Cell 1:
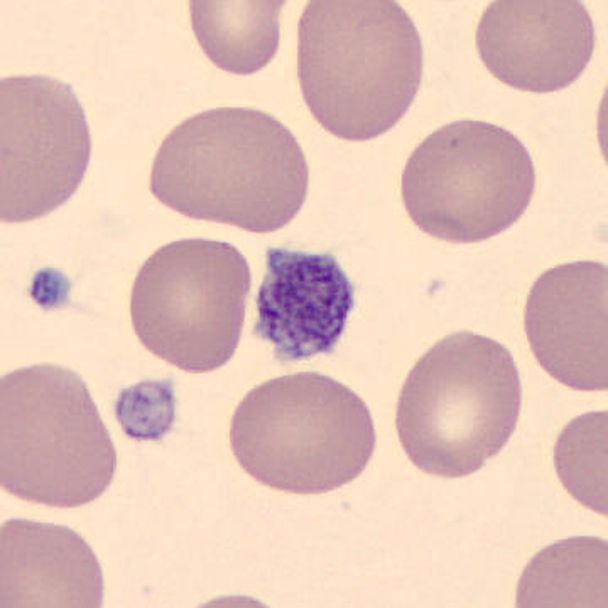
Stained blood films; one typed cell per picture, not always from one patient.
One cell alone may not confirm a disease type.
Giant platelet.
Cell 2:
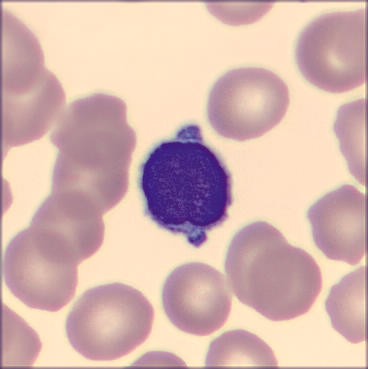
Lymphocyte.